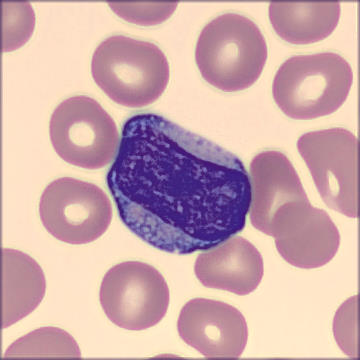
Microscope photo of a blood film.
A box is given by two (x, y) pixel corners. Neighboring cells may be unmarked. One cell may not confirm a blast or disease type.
Chronic lymphocytic leukemia cell: (103, 112)-(251, 257)